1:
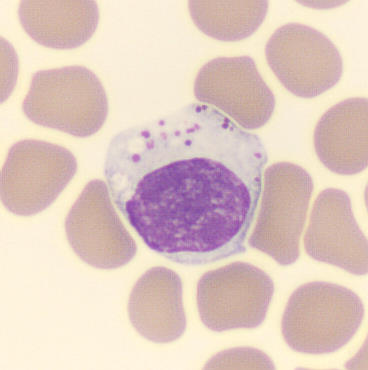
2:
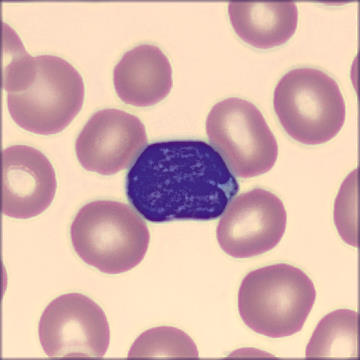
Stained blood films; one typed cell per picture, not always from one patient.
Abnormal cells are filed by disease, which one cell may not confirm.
1: large granular lymphocyte
2: chronic lymphocytic leukemia cell